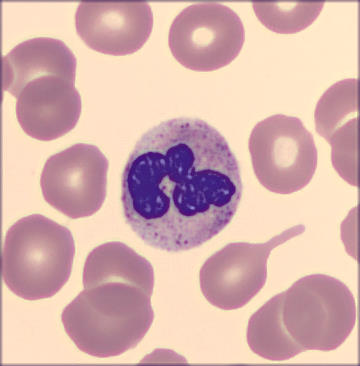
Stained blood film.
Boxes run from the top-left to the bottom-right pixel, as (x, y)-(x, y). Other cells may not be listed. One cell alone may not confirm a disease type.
Neutrophil: (119, 116)-(244, 254)